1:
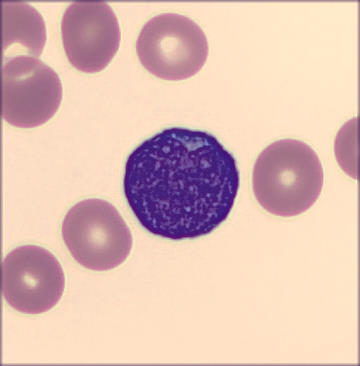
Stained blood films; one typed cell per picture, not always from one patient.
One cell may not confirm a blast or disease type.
Lymphoblast.
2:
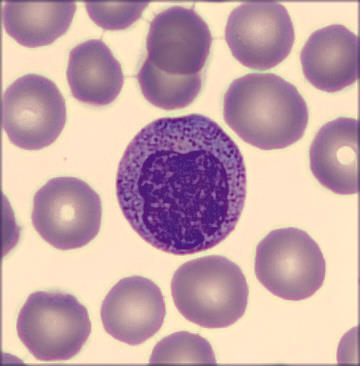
Myelocyte.